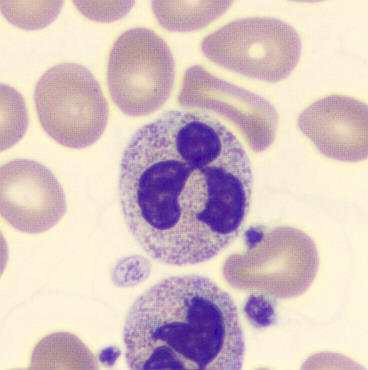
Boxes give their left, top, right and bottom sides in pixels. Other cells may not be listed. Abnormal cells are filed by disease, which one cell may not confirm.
Peripheral blood smear.
left=115, top=109, right=255, bottom=267: neutrophil
left=122, top=272, right=246, bottom=370: neutrophil